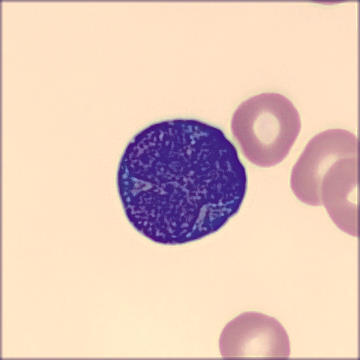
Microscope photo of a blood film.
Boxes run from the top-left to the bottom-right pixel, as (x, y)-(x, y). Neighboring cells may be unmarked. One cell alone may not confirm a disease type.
Acute promyelocytic leukemia (AML-M3) cell: (115, 115)-(249, 246)